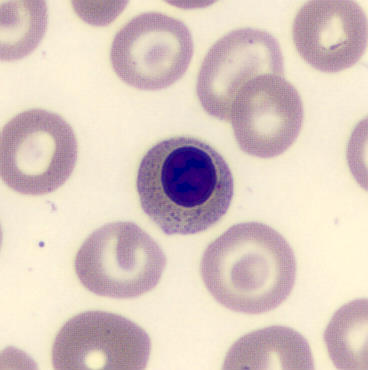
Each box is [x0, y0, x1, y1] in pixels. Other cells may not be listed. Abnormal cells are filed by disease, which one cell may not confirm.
Blood smear, cell morphology.
[135, 133, 235, 236]: erythroblast